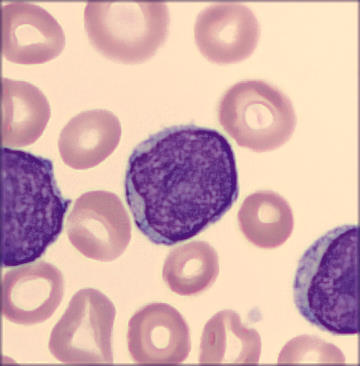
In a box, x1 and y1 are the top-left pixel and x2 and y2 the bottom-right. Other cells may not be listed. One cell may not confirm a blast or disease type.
Microscope photo of a blood film.
3 cells are marked: chronic lymphocytic leukemia cell (3).
Chronic lymphocytic leukemia cell: x1=0 y1=152 x2=67 y2=254
Chronic lymphocytic leukemia cell: x1=123 y1=123 x2=239 y2=247
Chronic lymphocytic leukemia cell: x1=279 y1=218 x2=360 y2=320